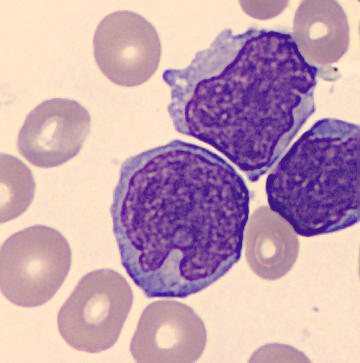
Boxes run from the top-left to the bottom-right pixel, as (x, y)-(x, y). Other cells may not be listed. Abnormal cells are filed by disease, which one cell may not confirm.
Stained blood film.
3 cells are marked: lymphoblast (3).
(107, 140)-(250, 300): lymphoblast
(176, 20)-(316, 155): lymphoblast
(268, 112)-(346, 230): lymphoblast